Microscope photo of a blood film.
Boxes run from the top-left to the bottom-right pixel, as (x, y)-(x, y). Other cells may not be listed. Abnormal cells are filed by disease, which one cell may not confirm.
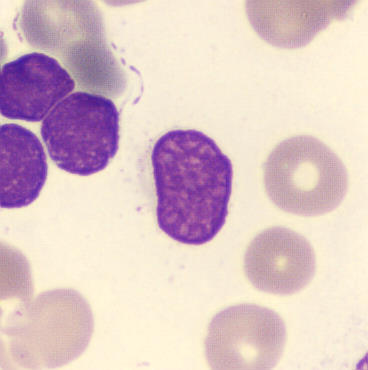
Lysed cell: (146, 123)-(237, 248)